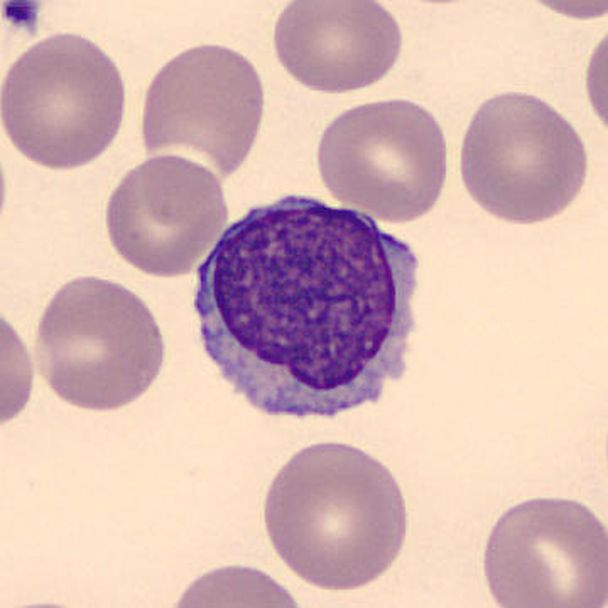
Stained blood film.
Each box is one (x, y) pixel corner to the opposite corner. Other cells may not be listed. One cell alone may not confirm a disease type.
(192, 192) to (421, 423): marginal zone lymphoma cell